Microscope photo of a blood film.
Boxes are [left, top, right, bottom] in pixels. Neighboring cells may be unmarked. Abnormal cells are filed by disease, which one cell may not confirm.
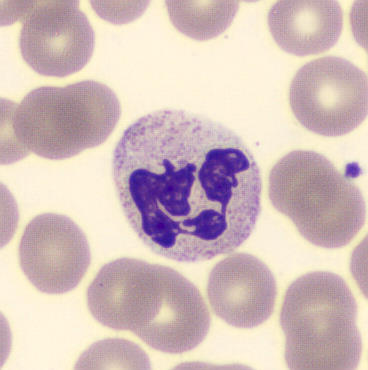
[111, 107, 263, 265]: neutrophil